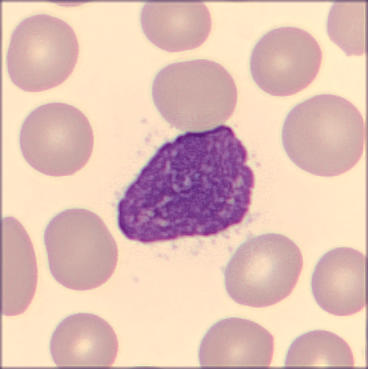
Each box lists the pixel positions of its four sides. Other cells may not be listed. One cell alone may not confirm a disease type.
Microscope photo of a blood film.
left=115, top=122, right=255, bottom=251: lysed cell